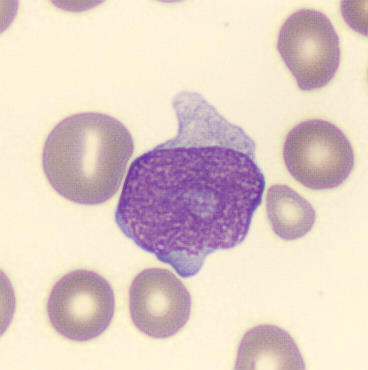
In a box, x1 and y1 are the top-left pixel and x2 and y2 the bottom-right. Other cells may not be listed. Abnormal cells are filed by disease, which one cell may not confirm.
Stained blood film.
Undifferentiated blast: x1=114 y1=93 x2=268 y2=281